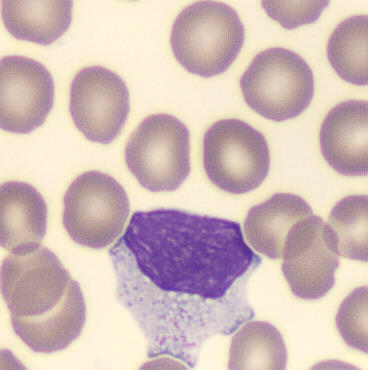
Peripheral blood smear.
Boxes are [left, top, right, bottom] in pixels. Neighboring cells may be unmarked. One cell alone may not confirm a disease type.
[106, 206, 260, 362]: large granular lymphocyte